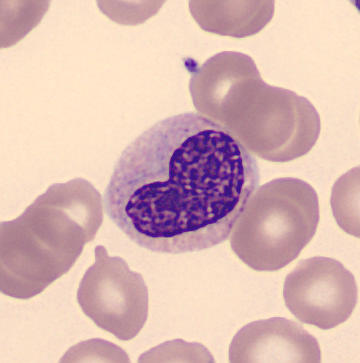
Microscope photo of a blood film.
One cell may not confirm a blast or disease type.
The cell is a metamyelocyte.